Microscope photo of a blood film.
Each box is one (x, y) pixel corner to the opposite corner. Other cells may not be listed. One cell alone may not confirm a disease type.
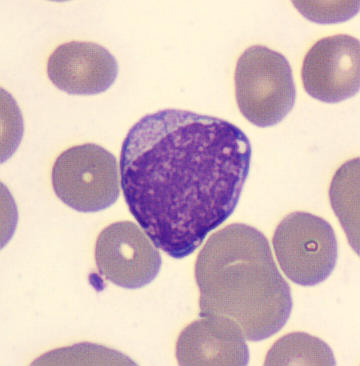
Mantle cell lymphoma cell: (116, 104) to (254, 257)